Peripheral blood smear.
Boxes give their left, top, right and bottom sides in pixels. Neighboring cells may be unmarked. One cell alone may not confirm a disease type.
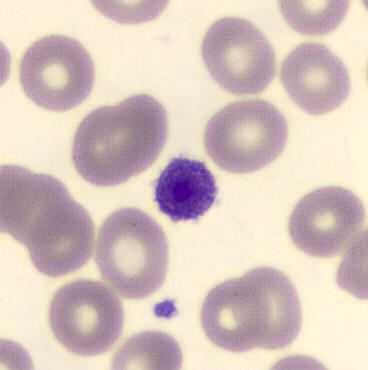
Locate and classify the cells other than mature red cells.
Giant platelet: left=152, top=156, right=219, bottom=221